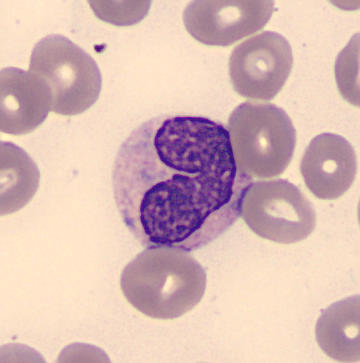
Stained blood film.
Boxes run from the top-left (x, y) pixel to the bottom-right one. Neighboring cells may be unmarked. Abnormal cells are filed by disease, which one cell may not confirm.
Metamyelocyte: (107, 113) to (245, 255)